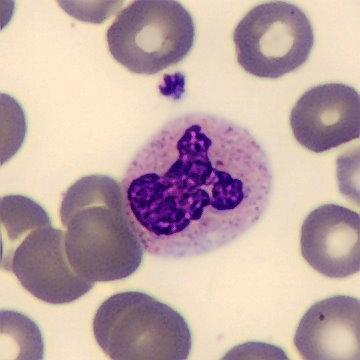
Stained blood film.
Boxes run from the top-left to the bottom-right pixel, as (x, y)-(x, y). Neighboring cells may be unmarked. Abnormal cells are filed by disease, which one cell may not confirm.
Neutrophil: (119, 112)-(274, 261)